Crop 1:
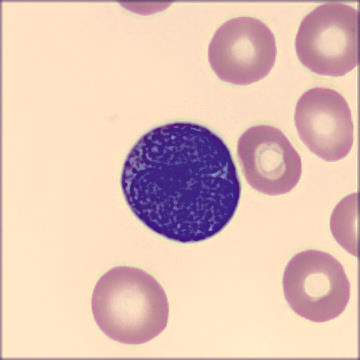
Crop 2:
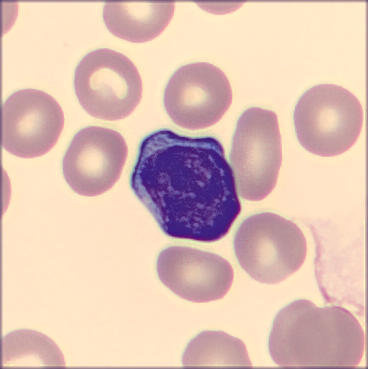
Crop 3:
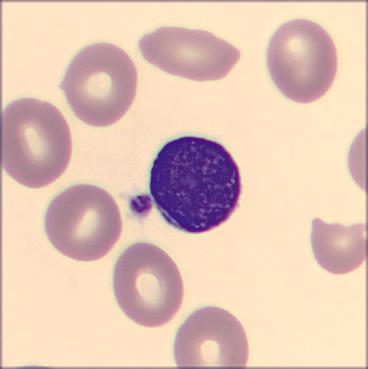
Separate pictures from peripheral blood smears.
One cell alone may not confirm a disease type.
Crop 1: acute promyelocytic leukemia (AML-M3) cell
Crop 2: chronic lymphocytic leukemia cell
Crop 3: lymphoblast